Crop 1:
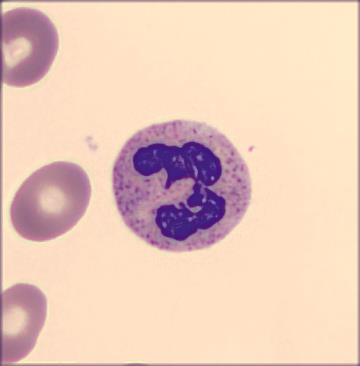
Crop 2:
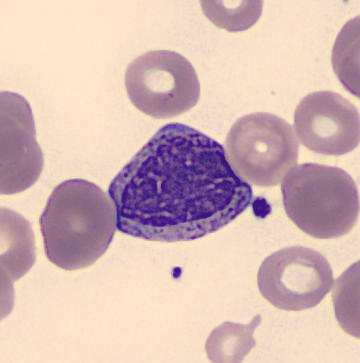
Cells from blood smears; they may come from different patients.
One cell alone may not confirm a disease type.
Crop 1: neutrophil
Crop 2: myelocyte